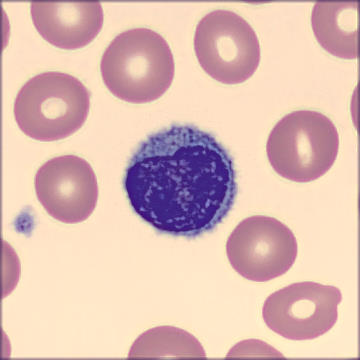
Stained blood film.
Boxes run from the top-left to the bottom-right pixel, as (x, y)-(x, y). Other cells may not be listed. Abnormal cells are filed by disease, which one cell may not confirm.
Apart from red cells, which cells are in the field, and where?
Chronic lymphocytic leukemia cell: (123, 121)-(239, 240)